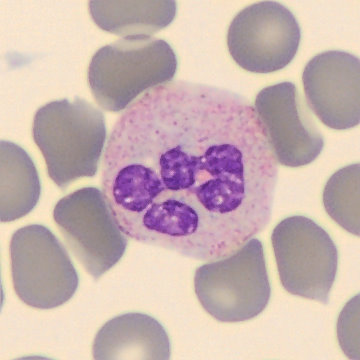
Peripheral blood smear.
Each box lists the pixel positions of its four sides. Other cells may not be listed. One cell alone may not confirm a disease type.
left=101, top=78, right=279, bottom=265: neutrophil